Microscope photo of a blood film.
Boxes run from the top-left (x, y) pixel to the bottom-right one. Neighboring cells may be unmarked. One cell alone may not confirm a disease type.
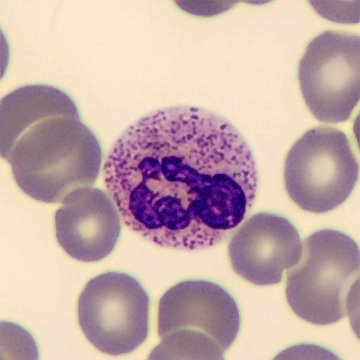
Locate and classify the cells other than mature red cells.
Neutrophil: (103, 102) to (260, 252)